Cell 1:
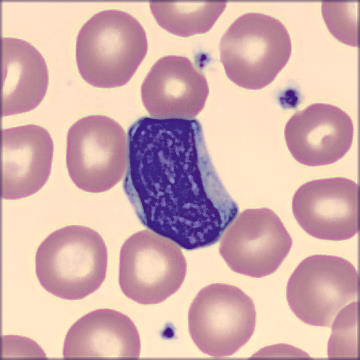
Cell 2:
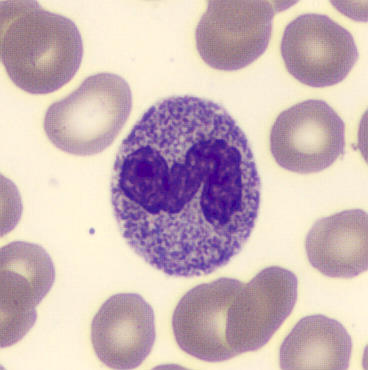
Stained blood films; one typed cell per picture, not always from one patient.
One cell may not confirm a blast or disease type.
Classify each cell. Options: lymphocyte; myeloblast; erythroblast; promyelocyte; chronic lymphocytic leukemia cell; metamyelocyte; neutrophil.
Cell 1: chronic lymphocytic leukemia cell
Cell 2: neutrophil